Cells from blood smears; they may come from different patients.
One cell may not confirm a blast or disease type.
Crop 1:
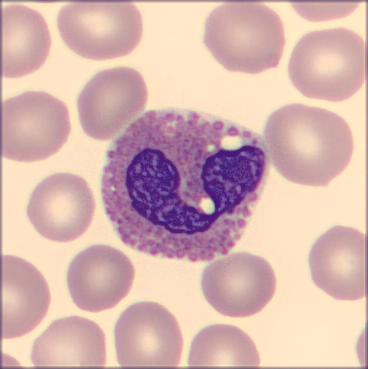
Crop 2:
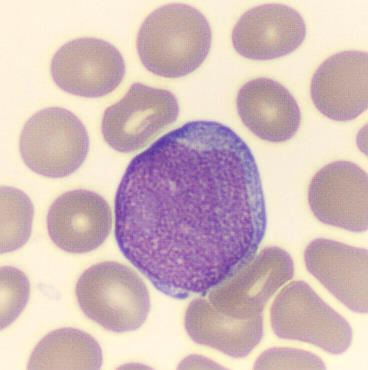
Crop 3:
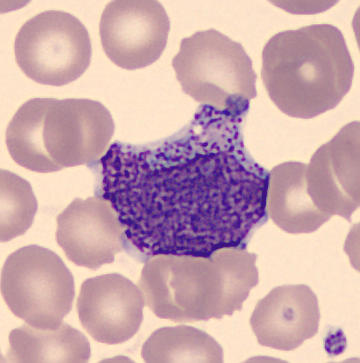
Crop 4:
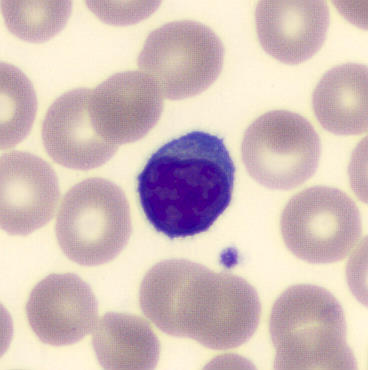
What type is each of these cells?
Crop 1: eosinophil
Crop 2: undifferentiated blast
Crop 3: promyelocyte
Crop 4: lymphocyte